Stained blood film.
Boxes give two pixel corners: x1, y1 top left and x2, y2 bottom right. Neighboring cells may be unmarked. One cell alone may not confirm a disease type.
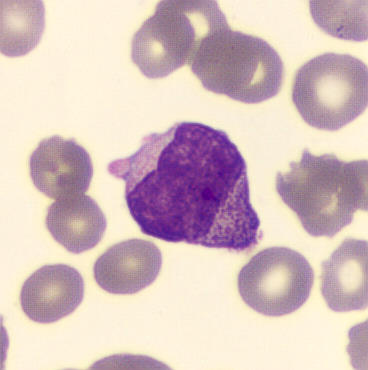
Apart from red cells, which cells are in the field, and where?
Acute promyelocytic leukemia (AML-M3) cell: x1=108 y1=118 x2=263 y2=254